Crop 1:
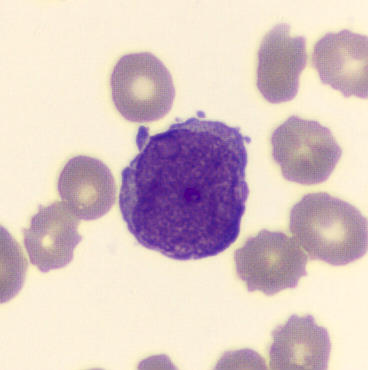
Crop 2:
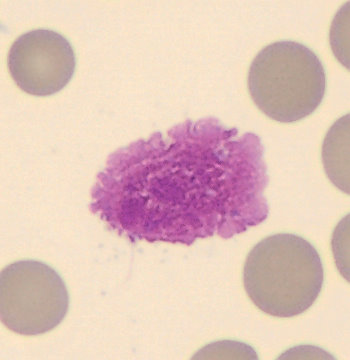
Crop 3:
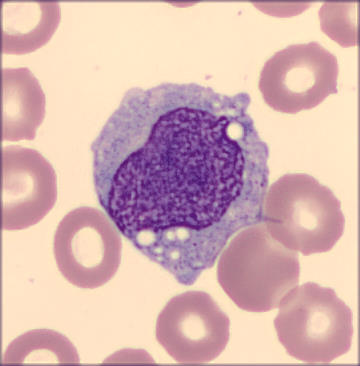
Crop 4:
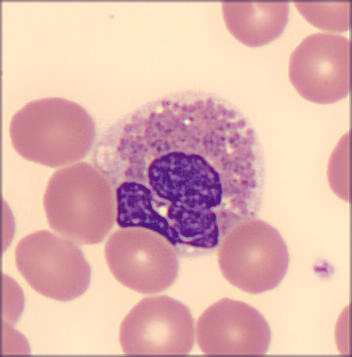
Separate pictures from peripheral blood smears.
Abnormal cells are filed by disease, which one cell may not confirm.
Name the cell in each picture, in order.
Crop 1: acute promyelocytic leukemia (AML-M3) cell
Crop 2: lysed cell
Crop 3: monocyte
Crop 4: eosinophil